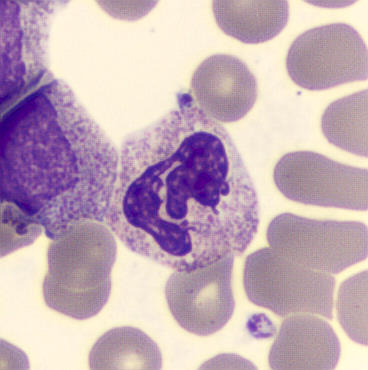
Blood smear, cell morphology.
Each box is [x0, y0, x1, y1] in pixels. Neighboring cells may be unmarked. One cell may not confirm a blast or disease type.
Neutrophil: [111, 116, 263, 262]